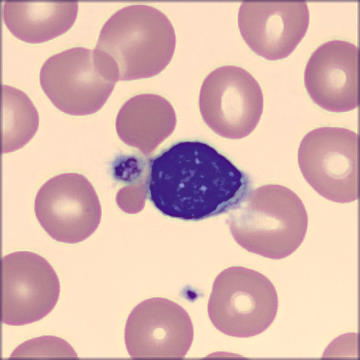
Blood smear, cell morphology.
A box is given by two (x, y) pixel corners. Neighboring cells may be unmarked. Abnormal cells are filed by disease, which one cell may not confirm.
Chronic lymphocytic leukemia cell: (148, 138)-(251, 220)